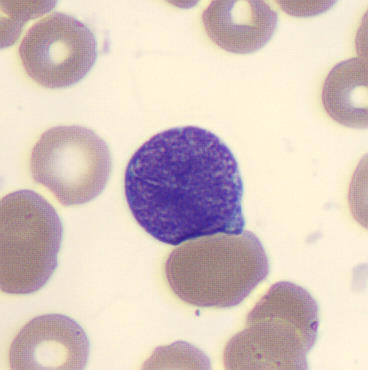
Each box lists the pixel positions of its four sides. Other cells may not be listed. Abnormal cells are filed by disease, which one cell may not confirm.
Blood smear, cell morphology.
left=121, top=123, right=248, bottom=247: undifferentiated blast